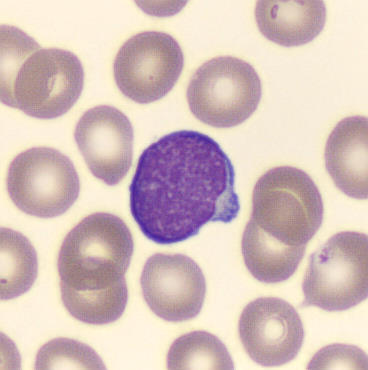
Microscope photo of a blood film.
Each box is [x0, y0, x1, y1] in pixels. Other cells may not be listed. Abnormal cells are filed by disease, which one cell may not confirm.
Lymphoblast: [127, 127, 241, 246]